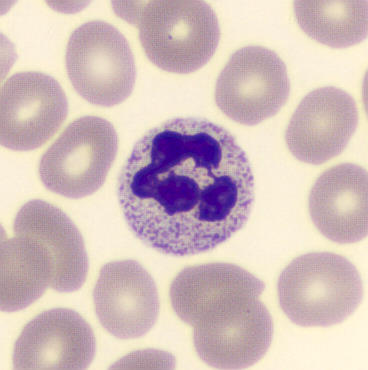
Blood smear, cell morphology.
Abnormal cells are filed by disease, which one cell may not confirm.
Neutrophil.